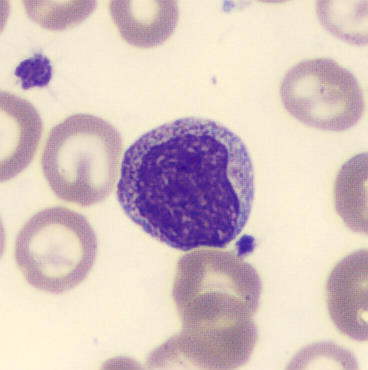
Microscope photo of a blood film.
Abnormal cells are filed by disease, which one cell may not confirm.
Classified as a myelocyte.